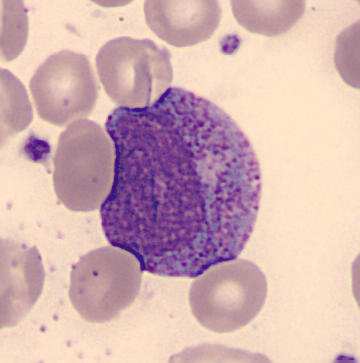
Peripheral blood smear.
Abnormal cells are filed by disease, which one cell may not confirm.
The cell is a promyelocyte.